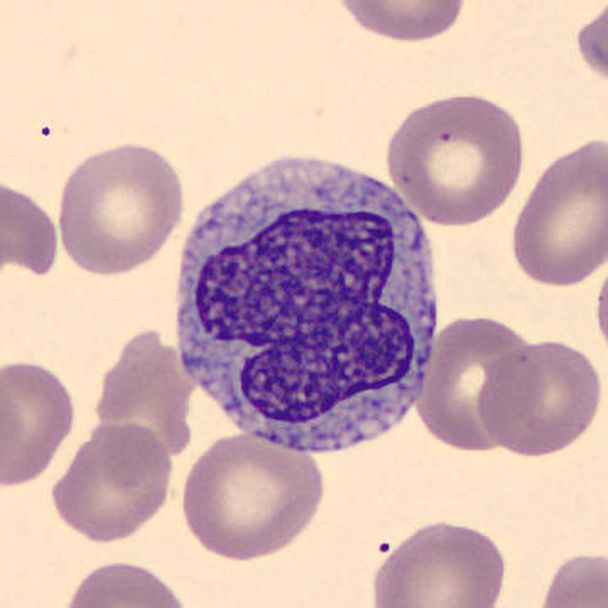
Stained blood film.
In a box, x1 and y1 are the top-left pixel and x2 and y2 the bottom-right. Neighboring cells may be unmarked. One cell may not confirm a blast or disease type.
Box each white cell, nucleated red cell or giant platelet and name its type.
Monocyte: x1=173 y1=156 x2=440 y2=457